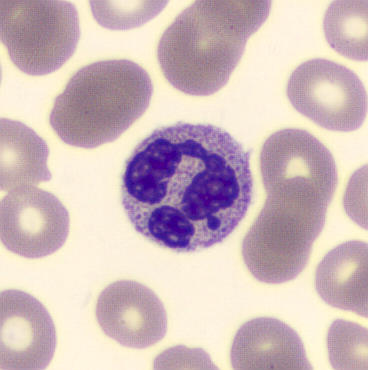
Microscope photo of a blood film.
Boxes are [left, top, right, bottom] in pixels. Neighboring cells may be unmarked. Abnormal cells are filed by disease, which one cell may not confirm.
Neutrophil: [119, 118, 257, 255]